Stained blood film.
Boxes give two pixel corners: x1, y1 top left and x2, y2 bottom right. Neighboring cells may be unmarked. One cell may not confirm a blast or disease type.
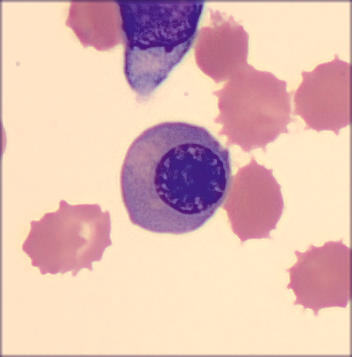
x1=120 y1=119 x2=231 y2=236: erythroblast